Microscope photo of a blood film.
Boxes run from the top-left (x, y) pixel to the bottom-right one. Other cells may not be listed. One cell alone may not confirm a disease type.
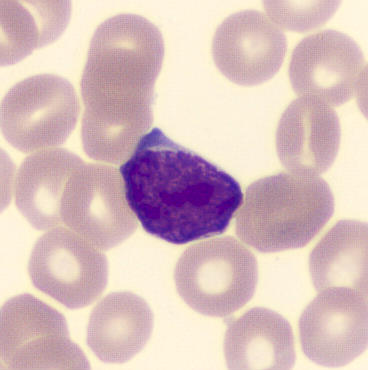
Follicular lymphoma cell: (121, 126) to (243, 247)